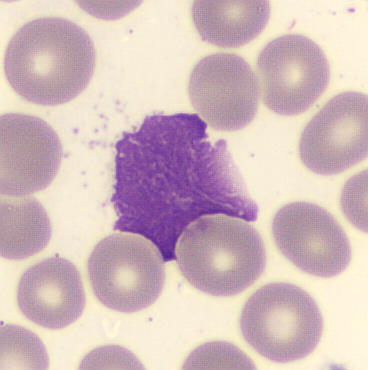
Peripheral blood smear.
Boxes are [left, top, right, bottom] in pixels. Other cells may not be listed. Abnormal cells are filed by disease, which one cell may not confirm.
Lysed cell: [106, 109, 254, 263]